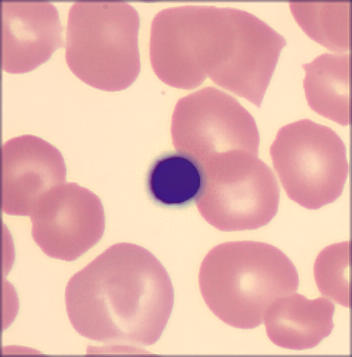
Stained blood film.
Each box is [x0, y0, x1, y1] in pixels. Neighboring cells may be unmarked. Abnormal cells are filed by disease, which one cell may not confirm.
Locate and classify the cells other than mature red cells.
Erythroblast: [144, 153, 202, 207]